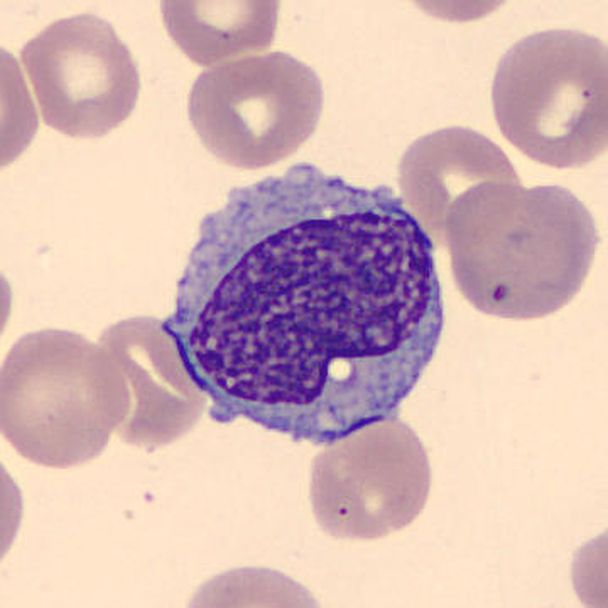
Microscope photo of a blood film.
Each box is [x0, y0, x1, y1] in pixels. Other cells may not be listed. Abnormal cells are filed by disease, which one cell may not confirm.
Monoblast: [166, 161, 452, 447]